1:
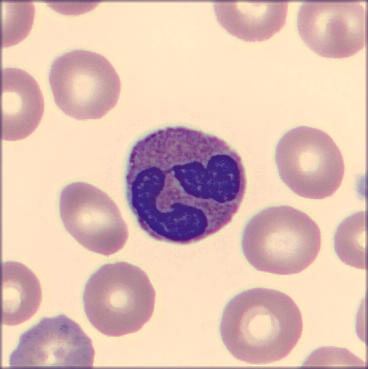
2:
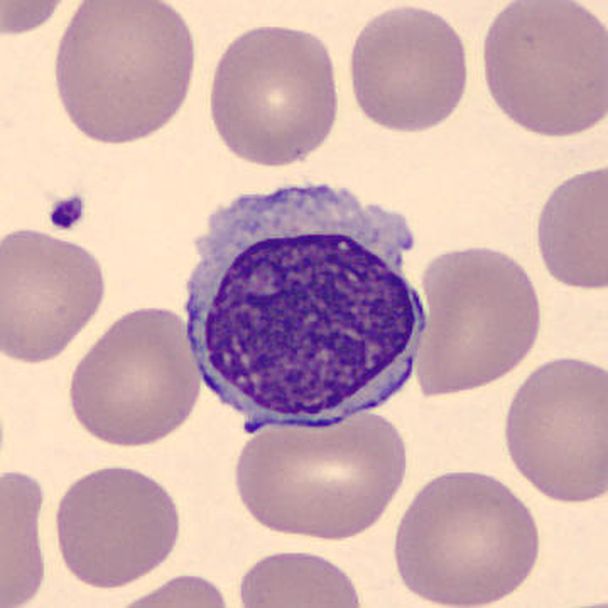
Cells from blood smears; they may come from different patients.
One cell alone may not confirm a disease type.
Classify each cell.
1: eosinophil
2: marginal zone lymphoma cell